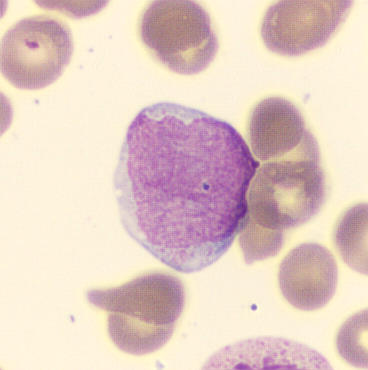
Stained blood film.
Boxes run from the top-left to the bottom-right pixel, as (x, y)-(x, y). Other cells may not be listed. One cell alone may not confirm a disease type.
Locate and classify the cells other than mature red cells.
Acute promyelocytic leukemia (AML-M3) cell: (110, 101)-(257, 274)